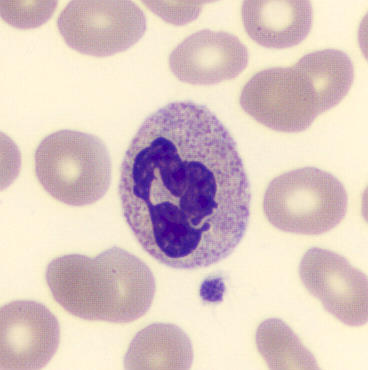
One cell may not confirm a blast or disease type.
Microscope photo of a blood film.
Neutrophil.